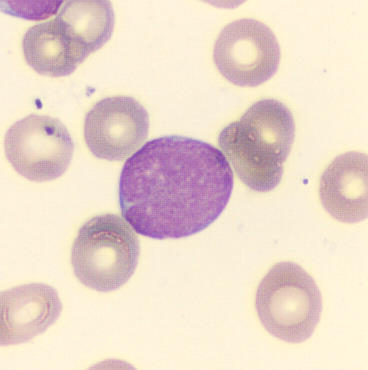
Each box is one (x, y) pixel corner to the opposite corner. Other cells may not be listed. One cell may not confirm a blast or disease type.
Microscope photo of a blood film.
(116, 133) to (234, 243): lymphoblast